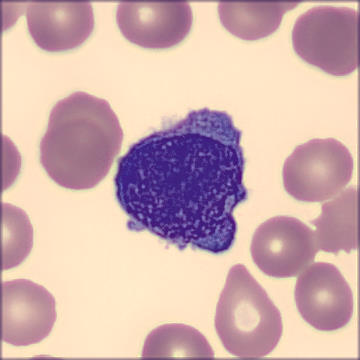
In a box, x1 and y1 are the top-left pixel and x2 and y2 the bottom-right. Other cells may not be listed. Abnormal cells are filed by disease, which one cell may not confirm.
Blood smear, cell morphology.
Acute promyelocytic leukemia (AML-M3) cell: x1=113 y1=105 x2=250 y2=254